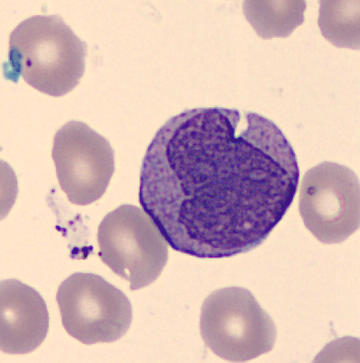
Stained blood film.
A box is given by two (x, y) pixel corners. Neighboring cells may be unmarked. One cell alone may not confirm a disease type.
Acute promyelocytic leukemia (AML-M3) cell: (136, 104)-(301, 260)